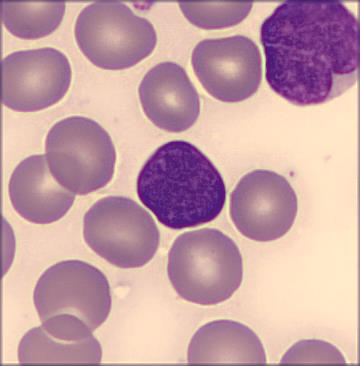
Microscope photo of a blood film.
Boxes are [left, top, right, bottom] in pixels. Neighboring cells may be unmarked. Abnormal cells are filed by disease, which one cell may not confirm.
Follicular lymphoma cell: [134, 136, 227, 229]
Follicular lymphoma cell: [256, 2, 360, 90]